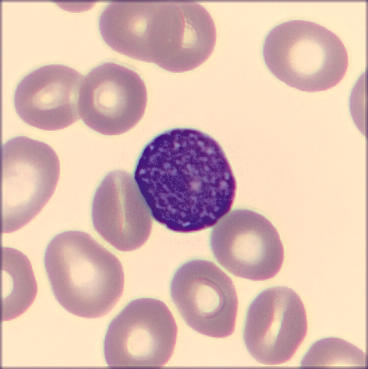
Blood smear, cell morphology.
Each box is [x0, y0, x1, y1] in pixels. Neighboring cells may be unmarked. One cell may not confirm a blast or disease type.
[132, 124, 236, 234]: lymphoblast